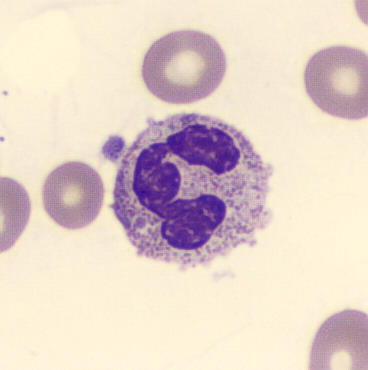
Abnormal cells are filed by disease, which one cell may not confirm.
Blood smear, cell morphology.
Cell type: neutrophil.